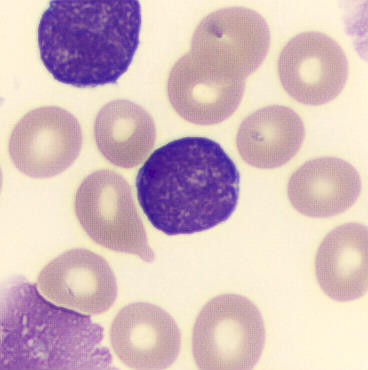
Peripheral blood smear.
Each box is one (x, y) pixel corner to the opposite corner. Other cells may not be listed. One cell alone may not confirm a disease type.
Lysed cell: (0, 279) to (140, 370)
Lymphocyte: (4, 0) to (195, 84)
Mantle cell lymphoma cell: (133, 133) to (242, 238)
3 cells are marked: lysed cell (1), lymphocyte (1) and mantle cell lymphoma cell (1).